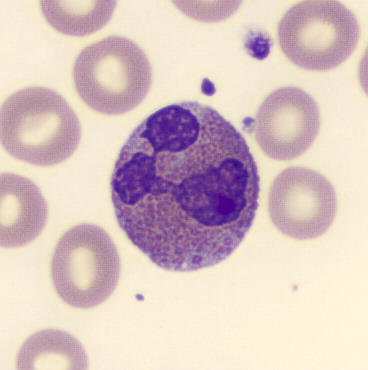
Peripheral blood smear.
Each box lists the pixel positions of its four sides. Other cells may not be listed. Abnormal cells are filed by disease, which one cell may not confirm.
left=107, top=100, right=262, bottom=274: eosinophil